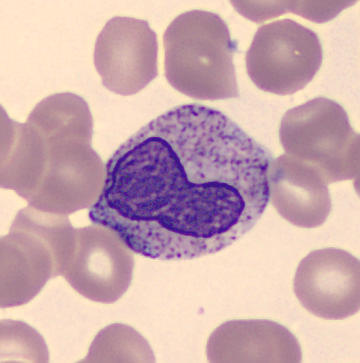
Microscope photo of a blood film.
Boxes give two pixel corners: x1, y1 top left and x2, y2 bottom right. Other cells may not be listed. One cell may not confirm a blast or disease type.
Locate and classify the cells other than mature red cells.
Metamyelocyte: x1=88 y1=102 x2=268 y2=264